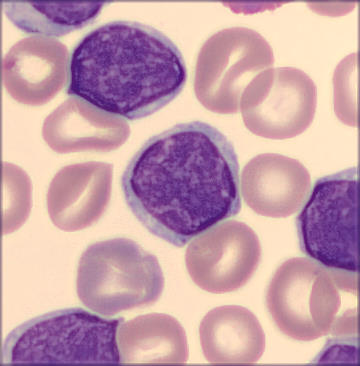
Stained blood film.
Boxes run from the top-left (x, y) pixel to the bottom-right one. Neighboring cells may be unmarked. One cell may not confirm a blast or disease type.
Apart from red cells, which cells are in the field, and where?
5 cells are marked: chronic lymphocytic leukemia cell (5).
Chronic lymphocytic leukemia cell: (2, 0) to (112, 38)
Chronic lymphocytic leukemia cell: (8, 282) to (131, 366)
Chronic lymphocytic leukemia cell: (68, 20) to (185, 121)
Chronic lymphocytic leukemia cell: (120, 121) to (241, 246)
Chronic lymphocytic leukemia cell: (295, 161) to (360, 272)